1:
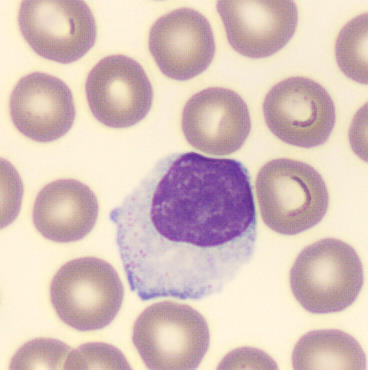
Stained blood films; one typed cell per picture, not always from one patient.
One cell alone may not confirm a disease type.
Large granular lymphocyte.
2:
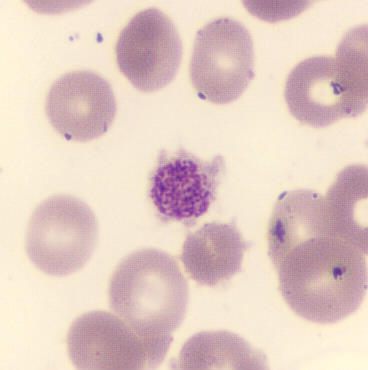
Giant platelet.